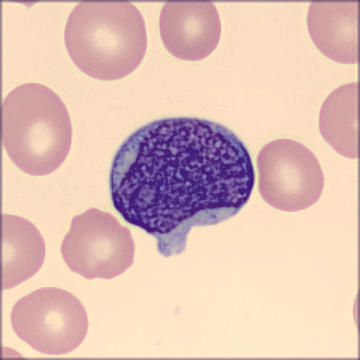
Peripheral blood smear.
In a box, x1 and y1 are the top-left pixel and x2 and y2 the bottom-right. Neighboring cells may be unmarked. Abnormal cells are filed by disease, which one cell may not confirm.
Undifferentiated blast: x1=107 y1=113 x2=256 y2=257